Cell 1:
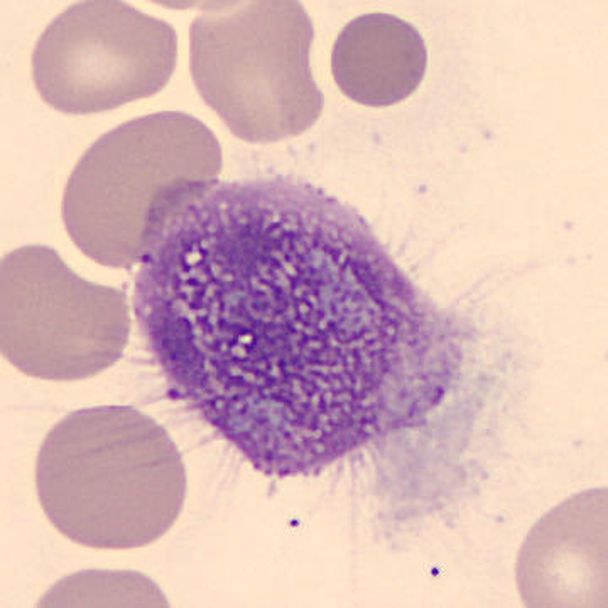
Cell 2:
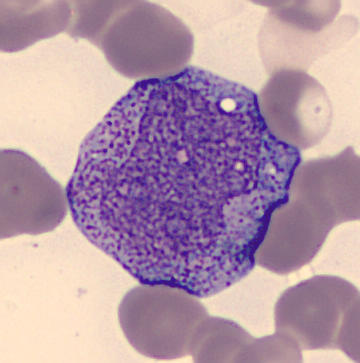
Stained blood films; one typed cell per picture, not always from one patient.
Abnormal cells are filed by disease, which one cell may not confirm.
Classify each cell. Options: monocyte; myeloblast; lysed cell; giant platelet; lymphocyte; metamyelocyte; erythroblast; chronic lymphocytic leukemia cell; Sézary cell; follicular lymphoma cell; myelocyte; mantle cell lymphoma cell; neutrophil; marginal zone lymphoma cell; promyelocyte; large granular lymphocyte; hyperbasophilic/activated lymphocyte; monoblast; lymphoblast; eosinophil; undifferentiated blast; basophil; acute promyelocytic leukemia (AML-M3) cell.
Cell 1: lysed cell
Cell 2: promyelocyte